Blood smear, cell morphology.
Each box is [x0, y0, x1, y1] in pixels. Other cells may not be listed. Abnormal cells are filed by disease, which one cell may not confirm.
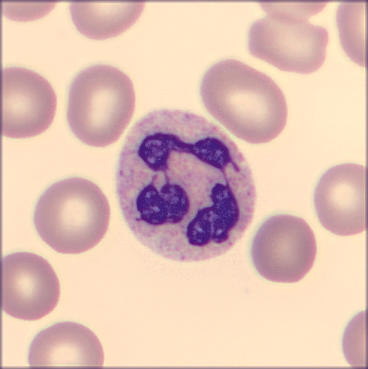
Neutrophil: [114, 107, 257, 264]